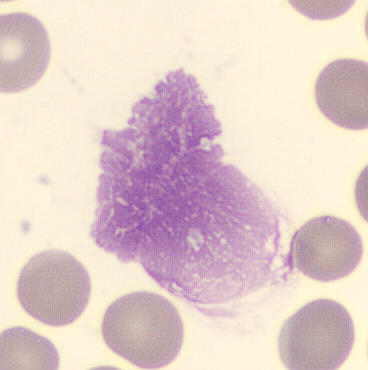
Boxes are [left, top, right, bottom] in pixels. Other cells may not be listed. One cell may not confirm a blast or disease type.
Stained blood film.
Lysed cell: [90, 66, 282, 314]